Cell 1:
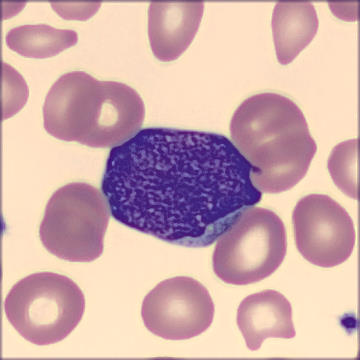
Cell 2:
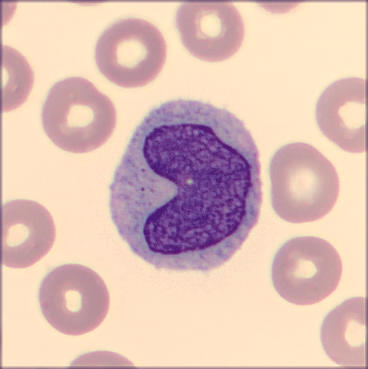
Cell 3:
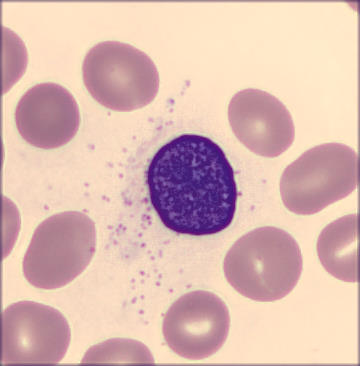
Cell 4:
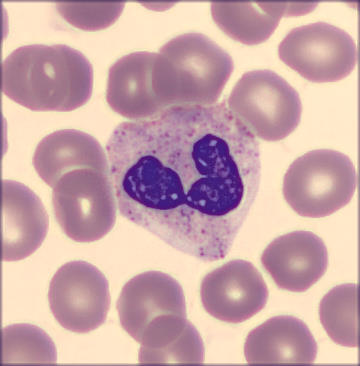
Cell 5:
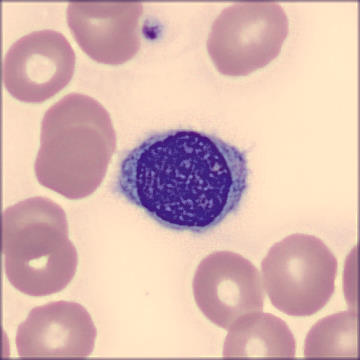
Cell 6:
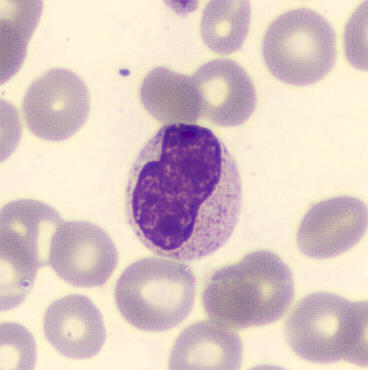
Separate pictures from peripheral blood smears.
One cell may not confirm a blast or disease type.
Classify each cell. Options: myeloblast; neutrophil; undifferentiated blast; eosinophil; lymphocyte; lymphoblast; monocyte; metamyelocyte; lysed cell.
Cell 1: undifferentiated blast
Cell 2: monocyte
Cell 3: lysed cell
Cell 4: neutrophil
Cell 5: lymphocyte
Cell 6: metamyelocyte